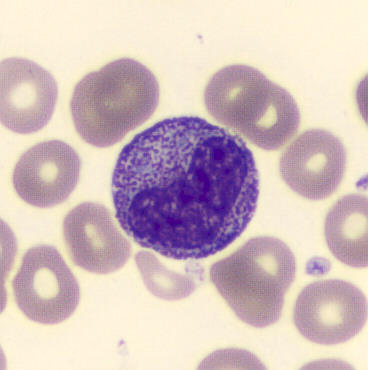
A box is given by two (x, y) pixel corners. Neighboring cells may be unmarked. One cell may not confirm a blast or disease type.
Microscope photo of a blood film.
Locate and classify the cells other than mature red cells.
Metamyelocyte: (108, 113)-(262, 264)